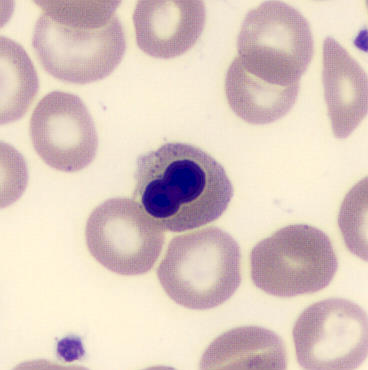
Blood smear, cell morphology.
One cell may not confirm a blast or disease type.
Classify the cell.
Erythroblast.